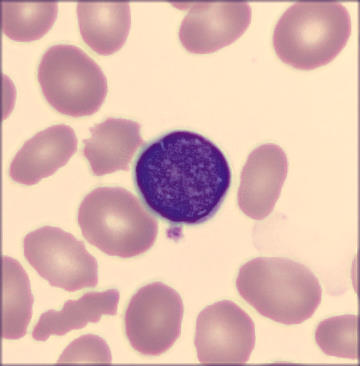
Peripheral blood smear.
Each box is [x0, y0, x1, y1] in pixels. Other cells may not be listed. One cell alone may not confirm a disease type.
Lymphoblast: [134, 127, 232, 225]